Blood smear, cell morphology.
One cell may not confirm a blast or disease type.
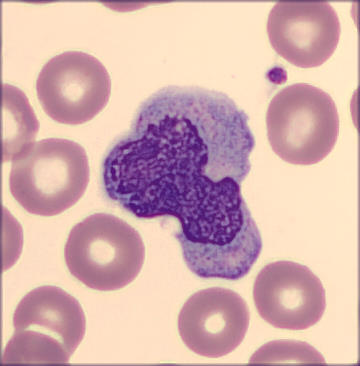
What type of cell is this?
Monocyte.